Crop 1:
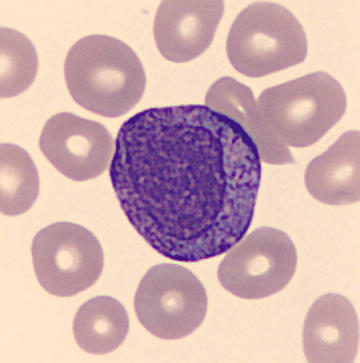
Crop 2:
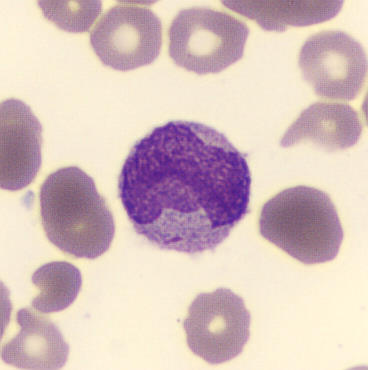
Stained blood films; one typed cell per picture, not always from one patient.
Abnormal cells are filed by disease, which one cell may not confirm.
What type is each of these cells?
Crop 1: promyelocyte
Crop 2: acute promyelocytic leukemia (AML-M3) cell